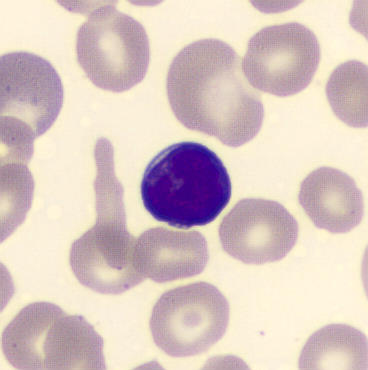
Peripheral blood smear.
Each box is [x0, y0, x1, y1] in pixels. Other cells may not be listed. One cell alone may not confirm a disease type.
Chronic lymphocytic leukemia cell: [138, 138, 234, 228]